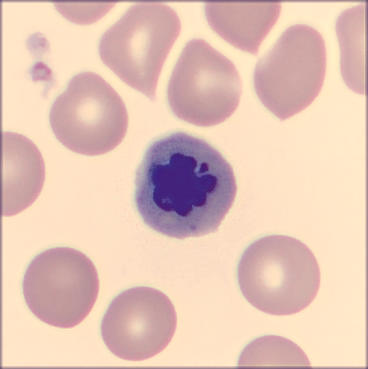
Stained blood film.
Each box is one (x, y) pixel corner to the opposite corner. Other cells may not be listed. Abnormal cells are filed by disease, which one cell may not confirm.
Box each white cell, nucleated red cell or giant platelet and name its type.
Erythroblast: (132, 131) to (236, 239)